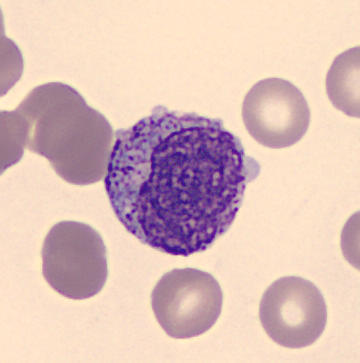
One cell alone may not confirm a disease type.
Microscope photo of a blood film.
This is a myelocyte.